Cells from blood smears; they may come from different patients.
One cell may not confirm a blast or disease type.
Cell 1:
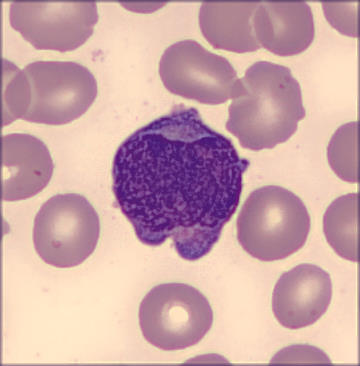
Acute promyelocytic leukemia (AML-M3) cell.
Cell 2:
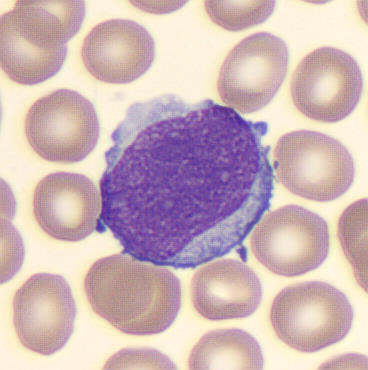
Mantle cell lymphoma cell.
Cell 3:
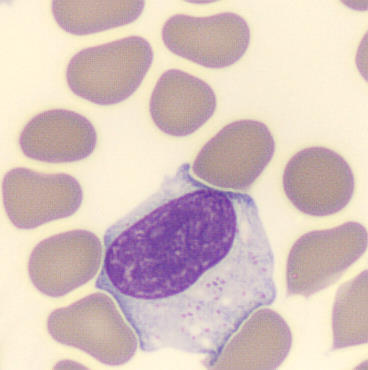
Large granular lymphocyte.
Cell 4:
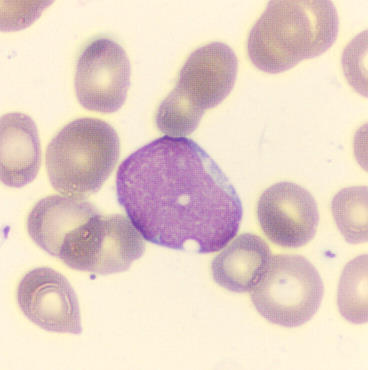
Lymphoblast.